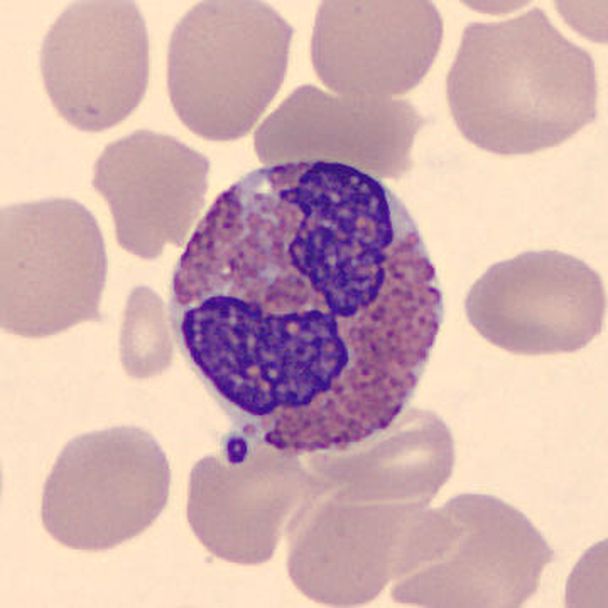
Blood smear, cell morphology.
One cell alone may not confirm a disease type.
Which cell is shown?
This is an eosinophil.